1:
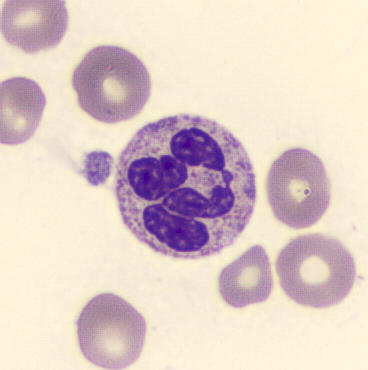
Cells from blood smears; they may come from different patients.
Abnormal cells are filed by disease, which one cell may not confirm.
Neutrophil.
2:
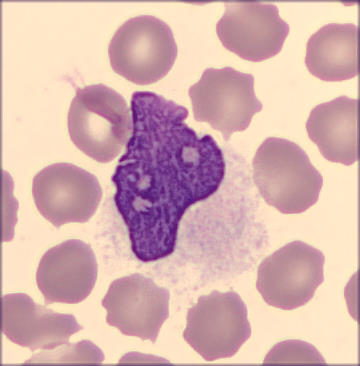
Lysed cell.